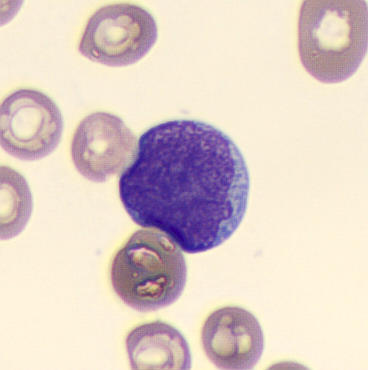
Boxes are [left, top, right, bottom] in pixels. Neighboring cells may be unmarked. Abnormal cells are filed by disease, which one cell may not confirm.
Stained blood film.
[116, 115, 256, 256]: acute promyelocytic leukemia (AML-M3) cell